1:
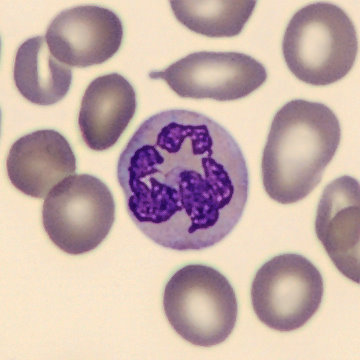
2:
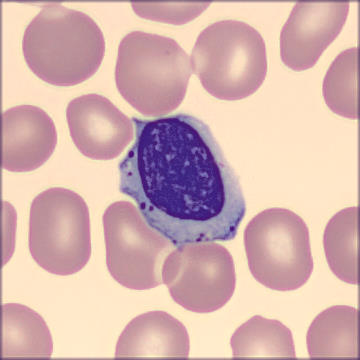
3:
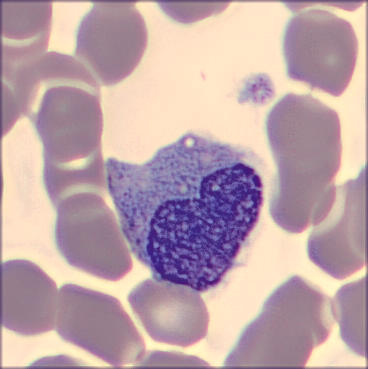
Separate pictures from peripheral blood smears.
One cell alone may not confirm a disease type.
1: neutrophil
2: large granular lymphocyte
3: monocyte